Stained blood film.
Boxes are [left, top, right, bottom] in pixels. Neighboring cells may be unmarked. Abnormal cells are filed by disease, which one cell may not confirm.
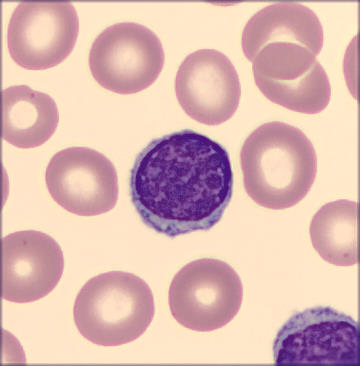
Chronic lymphocytic leukemia cell: [127, 128, 234, 238]